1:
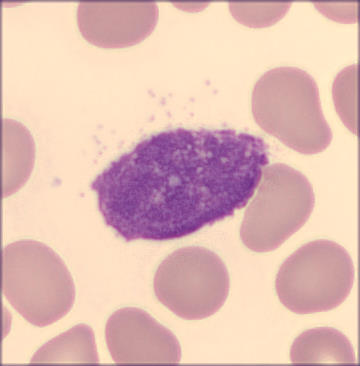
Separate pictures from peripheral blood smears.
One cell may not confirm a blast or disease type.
Lysed cell.
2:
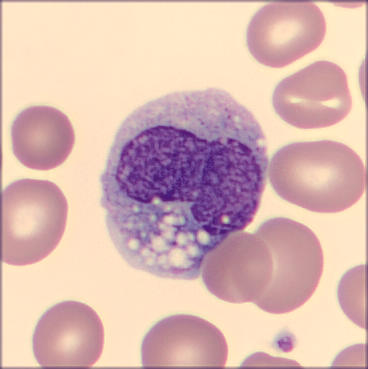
Monocyte.